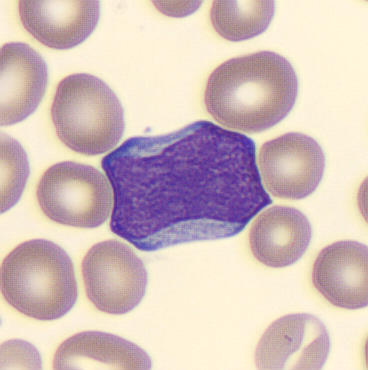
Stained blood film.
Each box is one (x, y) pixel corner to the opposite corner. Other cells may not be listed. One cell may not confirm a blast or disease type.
(100, 117) to (271, 255): myeloblast